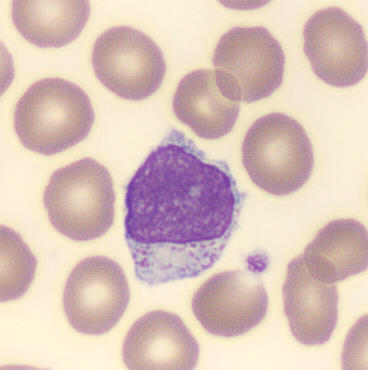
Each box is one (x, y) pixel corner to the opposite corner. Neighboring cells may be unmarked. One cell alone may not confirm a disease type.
Microscope photo of a blood film.
Large granular lymphocyte: (120, 128) to (243, 286)